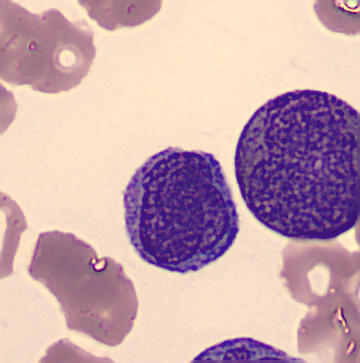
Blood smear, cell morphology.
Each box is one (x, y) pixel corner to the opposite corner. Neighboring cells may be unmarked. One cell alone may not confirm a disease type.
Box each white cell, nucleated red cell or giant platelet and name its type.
Monoblast: (120, 143) to (240, 274)
Monoblast: (231, 86) to (360, 243)